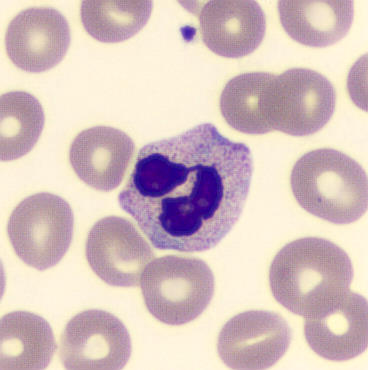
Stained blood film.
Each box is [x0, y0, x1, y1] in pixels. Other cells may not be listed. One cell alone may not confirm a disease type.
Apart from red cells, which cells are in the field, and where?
Neutrophil: [119, 120, 258, 256]